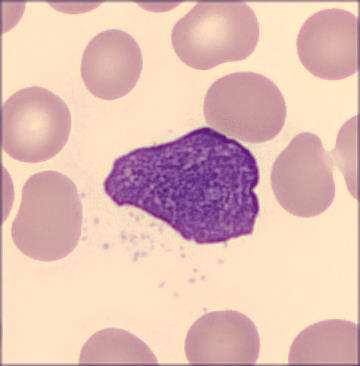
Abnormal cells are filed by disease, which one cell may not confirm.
Blood smear, cell morphology.
Lysed cell.